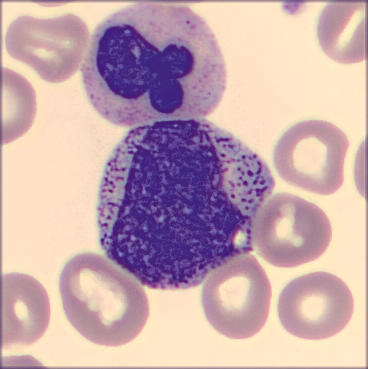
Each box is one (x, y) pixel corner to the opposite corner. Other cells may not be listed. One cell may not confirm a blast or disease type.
Microscope photo of a blood film.
Neutrophil: (76, 5) to (258, 114)
Myelocyte: (92, 114) to (270, 293)